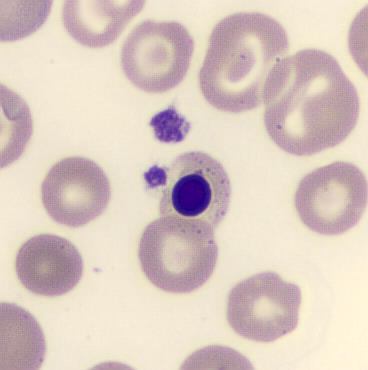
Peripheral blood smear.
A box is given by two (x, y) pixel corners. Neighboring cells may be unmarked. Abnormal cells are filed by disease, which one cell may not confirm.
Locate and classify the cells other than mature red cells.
Erythroblast: (160, 152)-(231, 235)